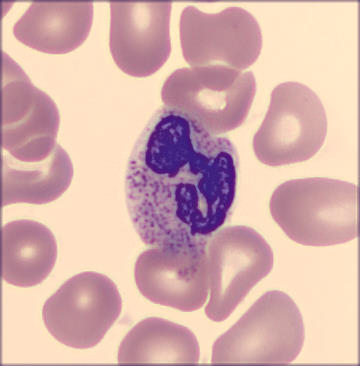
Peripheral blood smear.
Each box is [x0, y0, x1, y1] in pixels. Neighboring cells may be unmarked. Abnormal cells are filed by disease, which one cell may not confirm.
Neutrophil: [122, 107, 240, 266]